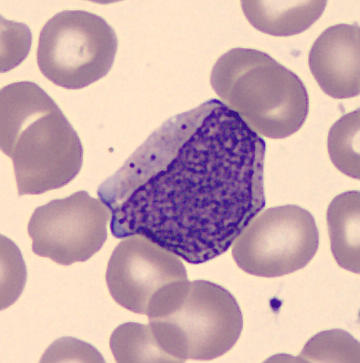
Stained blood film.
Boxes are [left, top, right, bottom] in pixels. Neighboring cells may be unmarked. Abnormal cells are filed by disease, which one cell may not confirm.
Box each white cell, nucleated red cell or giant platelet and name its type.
Myelocyte: [98, 99, 270, 266]